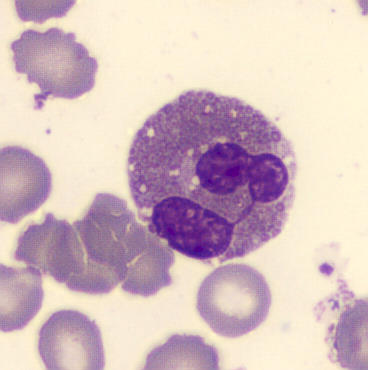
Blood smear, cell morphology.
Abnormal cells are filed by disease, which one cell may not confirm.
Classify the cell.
This is an eosinophil.